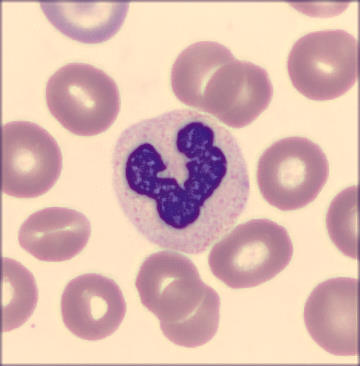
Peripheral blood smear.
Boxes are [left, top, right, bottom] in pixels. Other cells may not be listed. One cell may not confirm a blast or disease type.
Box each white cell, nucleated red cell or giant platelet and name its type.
Neutrophil: [109, 106, 249, 254]